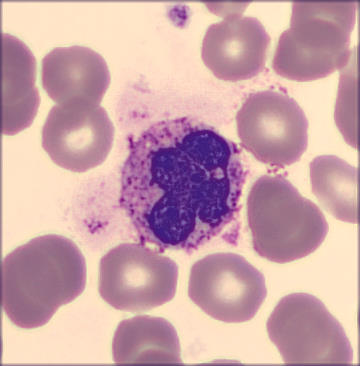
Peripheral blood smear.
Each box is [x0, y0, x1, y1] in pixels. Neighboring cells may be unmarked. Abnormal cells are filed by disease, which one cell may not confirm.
Basophil: [118, 115, 246, 255]